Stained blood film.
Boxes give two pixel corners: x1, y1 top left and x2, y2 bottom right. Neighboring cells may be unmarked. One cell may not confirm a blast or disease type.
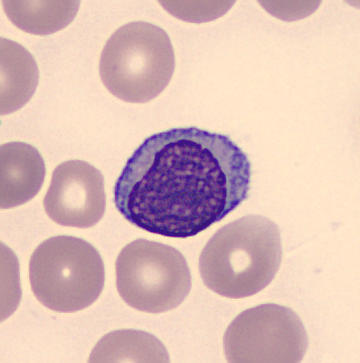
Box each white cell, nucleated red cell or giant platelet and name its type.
Chronic lymphocytic leukemia cell: x1=112 y1=122 x2=251 y2=239